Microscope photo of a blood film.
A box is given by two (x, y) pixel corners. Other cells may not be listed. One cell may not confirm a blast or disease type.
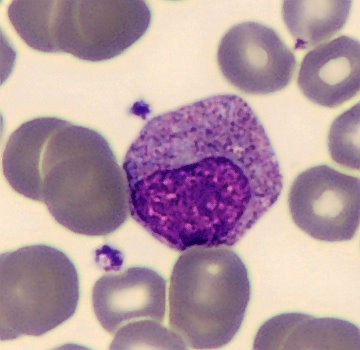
(120, 92)-(286, 253): myelocyte